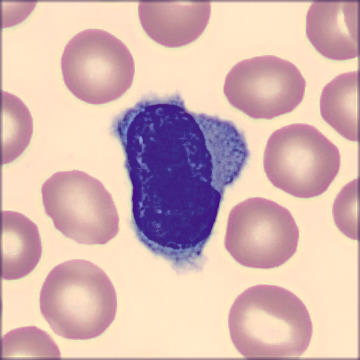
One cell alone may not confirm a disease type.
Stained blood film.
Sézary cell.